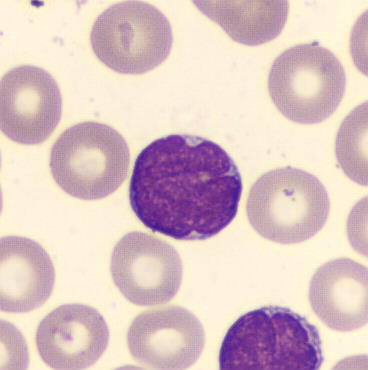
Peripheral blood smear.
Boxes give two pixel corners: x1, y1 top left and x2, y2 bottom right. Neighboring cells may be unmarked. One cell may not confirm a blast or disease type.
Mantle cell lymphoma cell: x1=127 y1=131 x2=243 y2=242